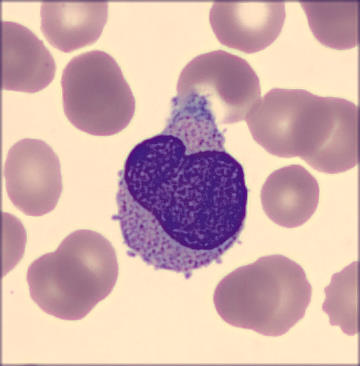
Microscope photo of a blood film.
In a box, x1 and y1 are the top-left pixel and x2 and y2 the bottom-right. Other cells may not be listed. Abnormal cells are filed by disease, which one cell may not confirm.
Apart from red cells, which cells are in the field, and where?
Acute promyelocytic leukemia (AML-M3) cell: x1=112 y1=98 x2=251 y2=274